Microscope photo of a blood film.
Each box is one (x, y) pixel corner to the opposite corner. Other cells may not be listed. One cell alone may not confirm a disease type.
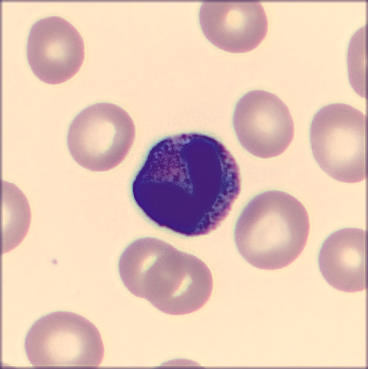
Basophil: (130, 128) to (241, 237)